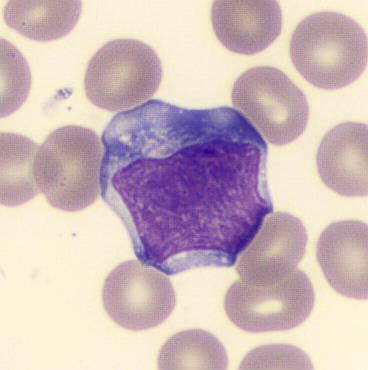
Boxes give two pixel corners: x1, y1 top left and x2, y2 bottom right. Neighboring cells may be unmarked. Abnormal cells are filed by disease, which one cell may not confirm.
Blood smear, cell morphology.
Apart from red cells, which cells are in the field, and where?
Hyperbasophilic/activated lymphocyte: x1=95 y1=96 x2=275 y2=276